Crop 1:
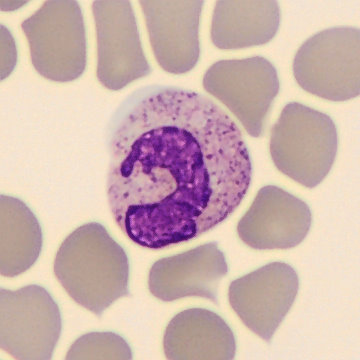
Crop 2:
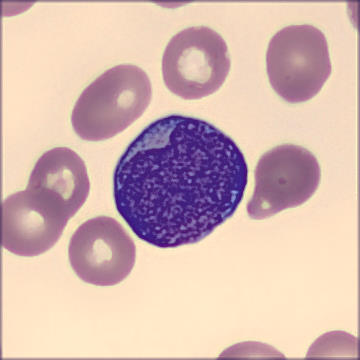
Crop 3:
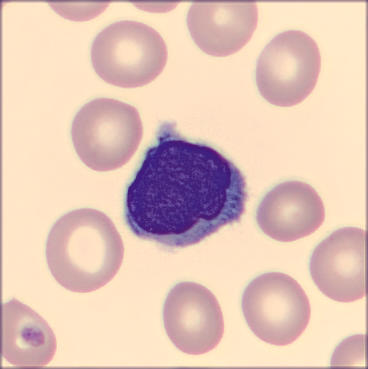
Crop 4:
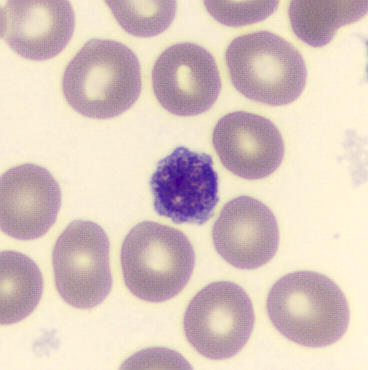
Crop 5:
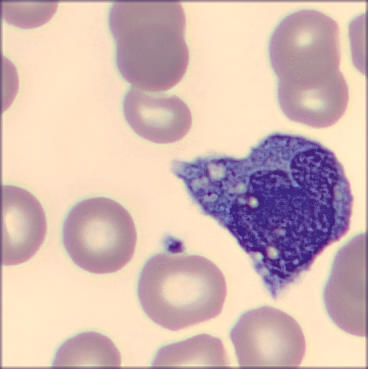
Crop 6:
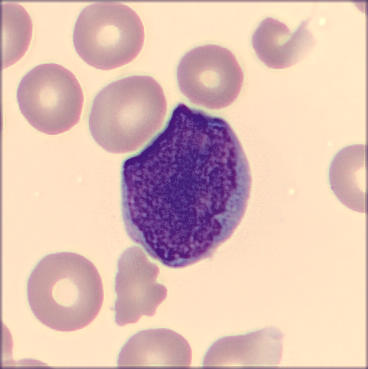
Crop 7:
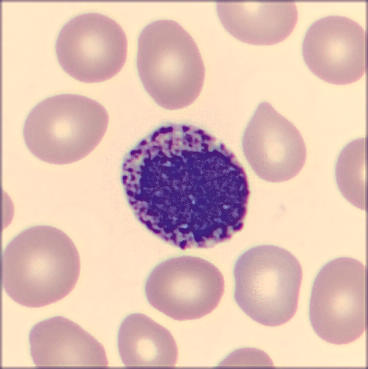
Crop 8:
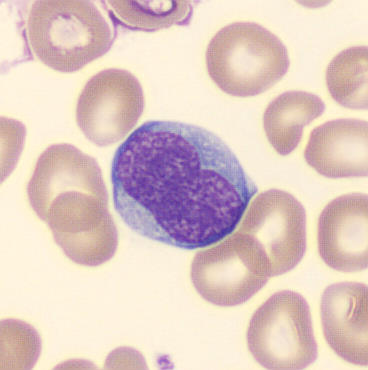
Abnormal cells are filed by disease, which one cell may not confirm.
Stained blood films; one typed cell per picture, not always from one patient.
Crop 1: neutrophil
Crop 2: undifferentiated blast
Crop 3: lymphocyte
Crop 4: giant platelet
Crop 5: monocyte
Crop 6: lymphoblast
Crop 7: basophil
Crop 8: hyperbasophilic/activated lymphocyte